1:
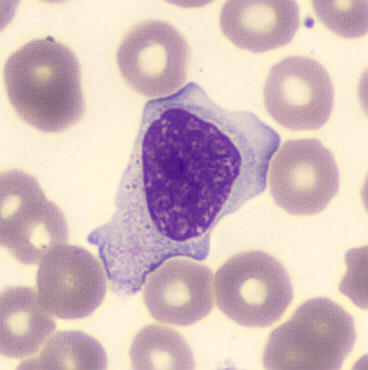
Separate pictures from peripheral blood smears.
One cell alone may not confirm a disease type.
Hyperbasophilic/activated lymphocyte.
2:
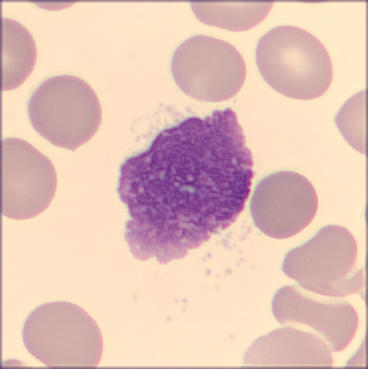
Lysed cell.
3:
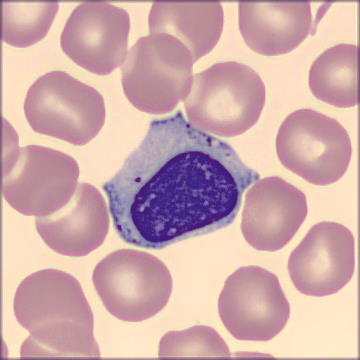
Large granular lymphocyte.
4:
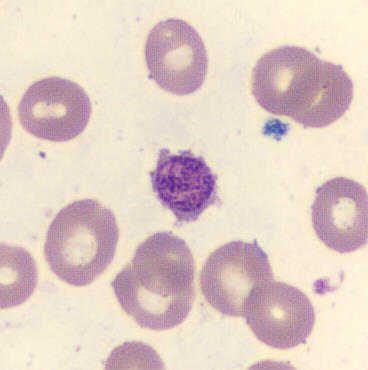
Giant platelet.